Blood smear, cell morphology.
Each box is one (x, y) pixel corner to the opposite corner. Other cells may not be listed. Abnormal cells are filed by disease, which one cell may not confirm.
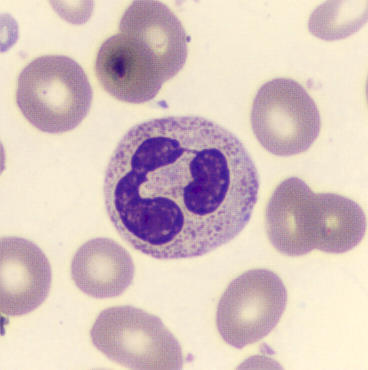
(100, 113) to (261, 262): neutrophil